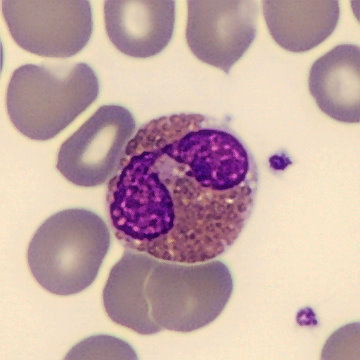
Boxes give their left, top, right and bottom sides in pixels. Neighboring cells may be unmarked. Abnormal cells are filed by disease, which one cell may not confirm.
Microscope photo of a blood film.
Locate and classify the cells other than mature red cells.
Eosinophil: left=102, top=110, right=262, bottom=265